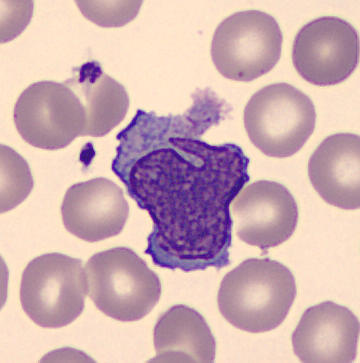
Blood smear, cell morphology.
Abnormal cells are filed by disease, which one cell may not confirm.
Hyperbasophilic/activated lymphocyte.